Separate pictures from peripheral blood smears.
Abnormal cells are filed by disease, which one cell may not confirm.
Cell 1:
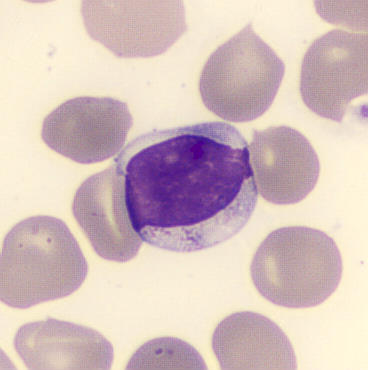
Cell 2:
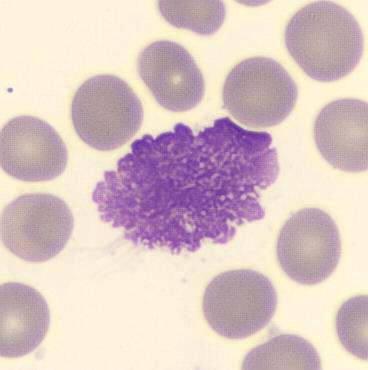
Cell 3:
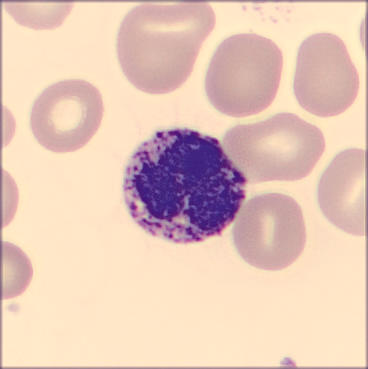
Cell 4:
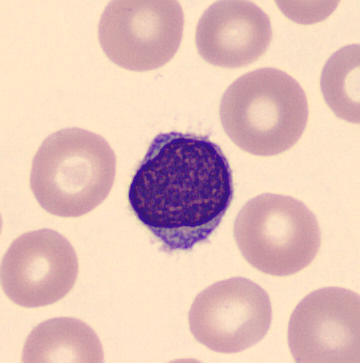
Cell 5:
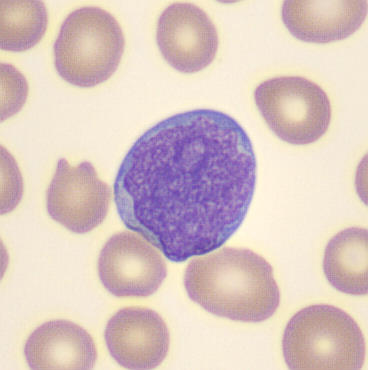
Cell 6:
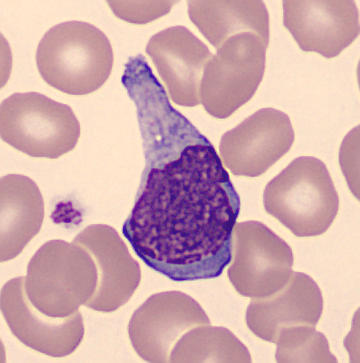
Cell 1: large granular lymphocyte
Cell 2: lysed cell
Cell 3: basophil
Cell 4: marginal zone lymphoma cell
Cell 5: undifferentiated blast
Cell 6: hyperbasophilic/activated lymphocyte